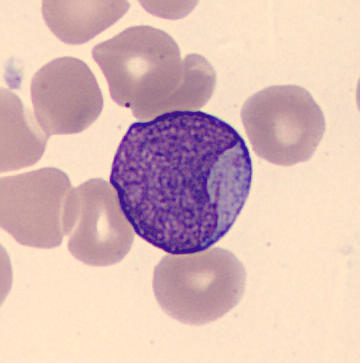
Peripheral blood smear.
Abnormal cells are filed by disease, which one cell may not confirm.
Monoblast.